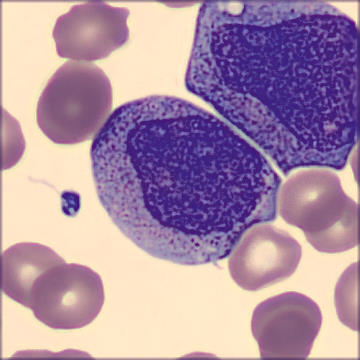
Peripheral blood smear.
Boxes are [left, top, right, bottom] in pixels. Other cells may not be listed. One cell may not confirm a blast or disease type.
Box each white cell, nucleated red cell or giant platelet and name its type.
Acute promyelocytic leukemia (AML-M3) cell: [88, 93, 280, 268]
Acute promyelocytic leukemia (AML-M3) cell: [185, 2, 357, 173]